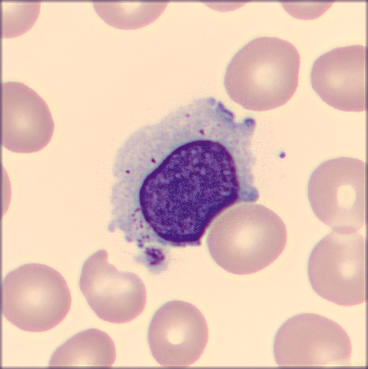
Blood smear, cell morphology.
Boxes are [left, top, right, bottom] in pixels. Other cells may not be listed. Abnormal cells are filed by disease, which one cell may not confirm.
Large granular lymphocyte: [109, 97, 256, 265]